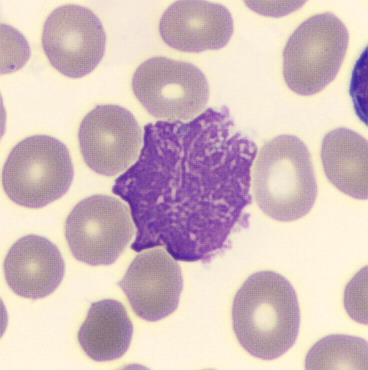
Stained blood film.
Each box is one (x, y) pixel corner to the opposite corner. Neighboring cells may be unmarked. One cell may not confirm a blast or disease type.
Lysed cell: (113, 102) to (260, 265)